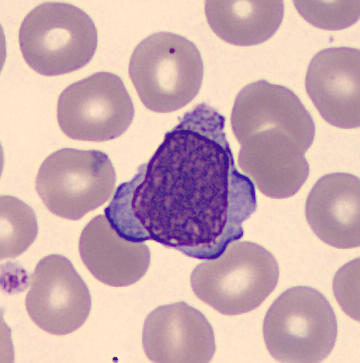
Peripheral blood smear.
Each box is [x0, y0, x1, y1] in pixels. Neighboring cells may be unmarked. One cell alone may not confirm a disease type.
[109, 103, 255, 260]: large granular lymphocyte